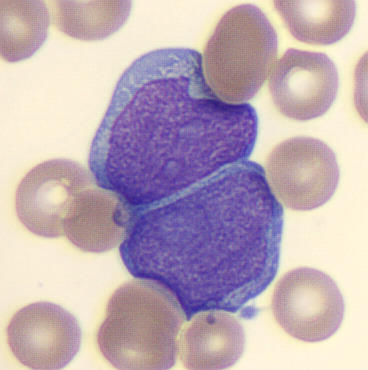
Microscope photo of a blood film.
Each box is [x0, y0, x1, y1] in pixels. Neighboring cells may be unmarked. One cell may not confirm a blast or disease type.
[80, 38, 254, 200]: myeloblast
[106, 147, 309, 316]: myeloblast